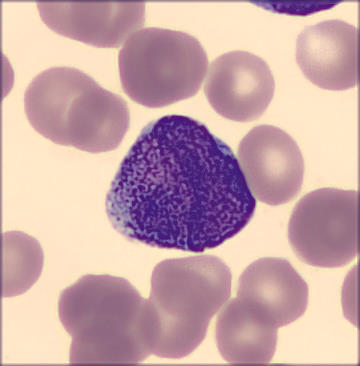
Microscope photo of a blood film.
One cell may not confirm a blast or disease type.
This is an acute promyelocytic leukemia (AML-M3) cell.